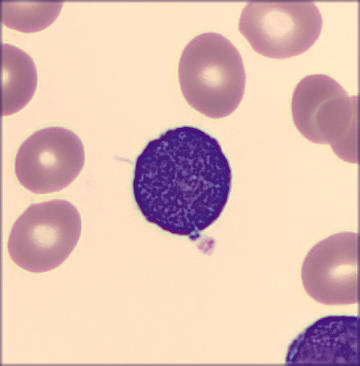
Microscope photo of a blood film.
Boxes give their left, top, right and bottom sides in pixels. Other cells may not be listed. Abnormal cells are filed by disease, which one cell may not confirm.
Lymphoblast: left=130, top=123, right=232, bottom=237